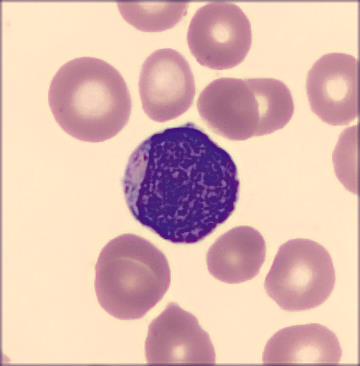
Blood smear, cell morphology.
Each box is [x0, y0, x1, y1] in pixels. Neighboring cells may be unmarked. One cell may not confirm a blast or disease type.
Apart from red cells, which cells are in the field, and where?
Myelocyte: [121, 123, 241, 245]